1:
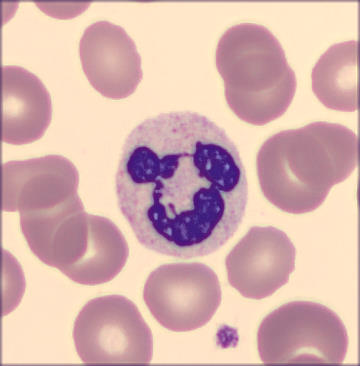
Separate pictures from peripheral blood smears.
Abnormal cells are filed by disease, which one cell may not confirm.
Neutrophil.
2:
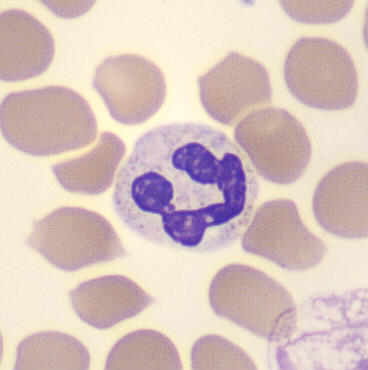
Neutrophil.
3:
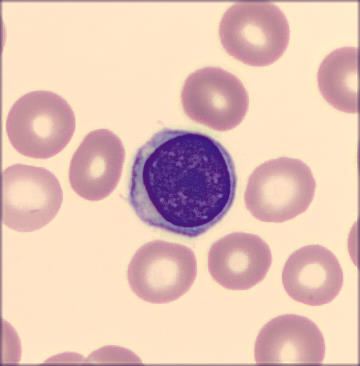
Lymphocyte.
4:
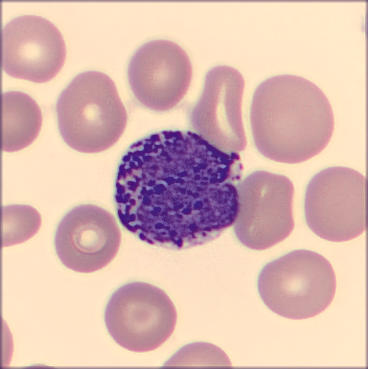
Basophil.